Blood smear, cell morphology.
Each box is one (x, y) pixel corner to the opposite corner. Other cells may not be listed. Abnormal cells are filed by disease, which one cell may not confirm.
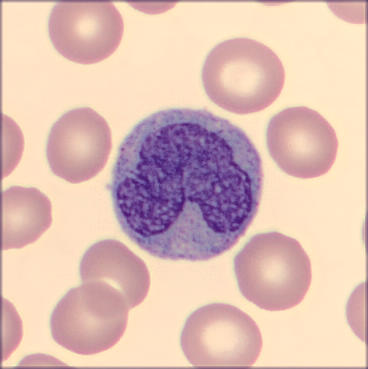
Monocyte: (108, 106) to (264, 262)